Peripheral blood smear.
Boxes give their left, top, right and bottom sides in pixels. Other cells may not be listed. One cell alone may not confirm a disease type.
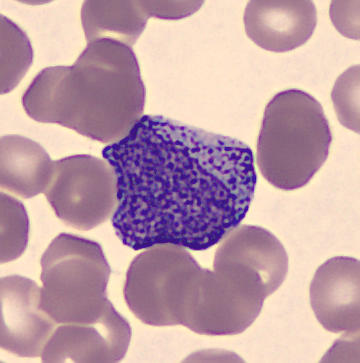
Promyelocyte: left=100, top=113, right=257, bottom=254